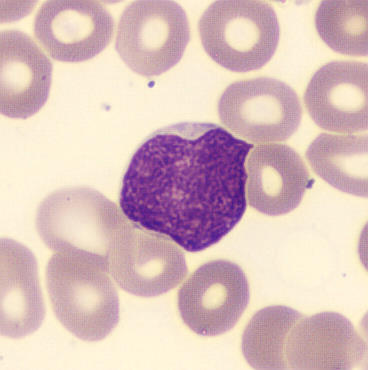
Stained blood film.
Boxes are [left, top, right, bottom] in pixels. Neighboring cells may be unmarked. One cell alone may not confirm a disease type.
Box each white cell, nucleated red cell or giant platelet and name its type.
Myeloblast: [116, 117, 255, 253]